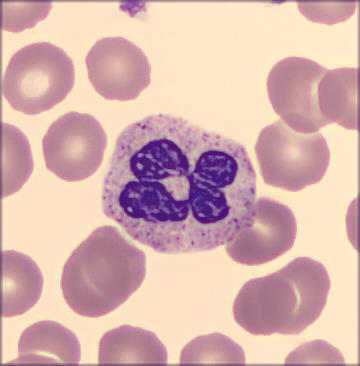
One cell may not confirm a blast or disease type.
Peripheral blood smear.
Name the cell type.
Neutrophil.